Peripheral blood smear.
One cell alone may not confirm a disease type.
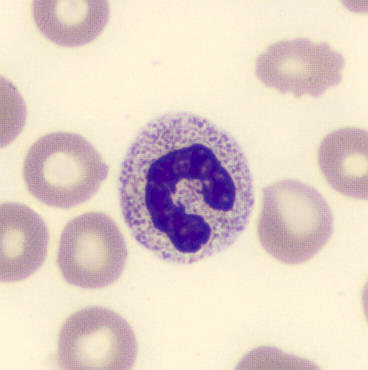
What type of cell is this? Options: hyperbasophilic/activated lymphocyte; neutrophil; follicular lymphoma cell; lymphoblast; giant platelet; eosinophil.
Neutrophil.